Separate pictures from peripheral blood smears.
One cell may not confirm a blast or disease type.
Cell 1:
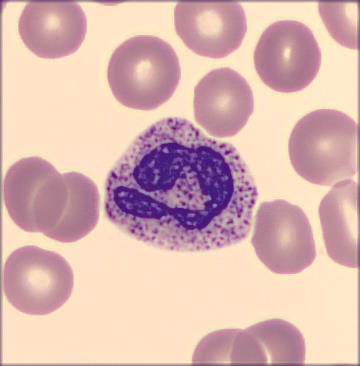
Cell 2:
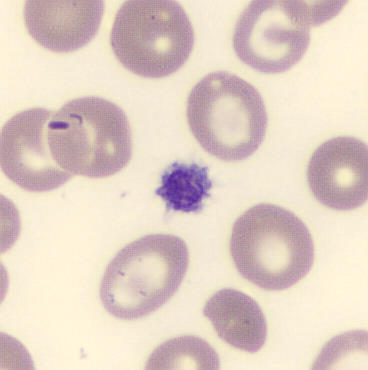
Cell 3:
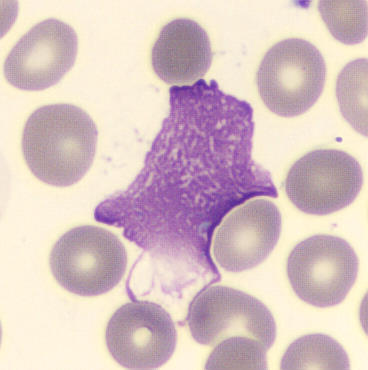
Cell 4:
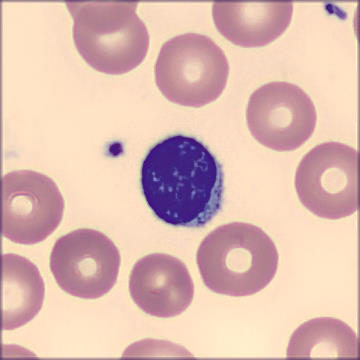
Cell 1: neutrophil
Cell 2: giant platelet
Cell 3: lysed cell
Cell 4: chronic lymphocytic leukemia cell